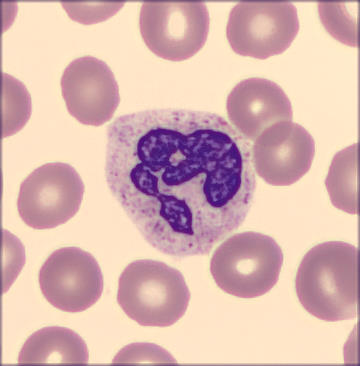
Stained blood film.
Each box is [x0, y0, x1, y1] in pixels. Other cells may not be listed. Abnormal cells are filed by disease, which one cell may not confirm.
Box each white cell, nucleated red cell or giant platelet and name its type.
Neutrophil: [103, 103, 254, 258]